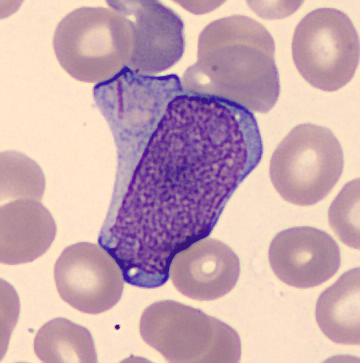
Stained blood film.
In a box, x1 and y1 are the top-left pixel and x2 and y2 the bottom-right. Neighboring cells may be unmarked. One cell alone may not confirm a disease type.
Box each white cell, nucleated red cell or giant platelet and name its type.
Myeloblast: x1=91 y1=59 x2=263 y2=289